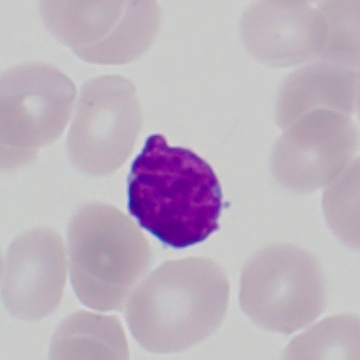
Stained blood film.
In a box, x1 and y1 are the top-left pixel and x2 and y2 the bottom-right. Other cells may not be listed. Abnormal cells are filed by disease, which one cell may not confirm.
Follicular lymphoma cell: x1=124 y1=130 x2=226 y2=251